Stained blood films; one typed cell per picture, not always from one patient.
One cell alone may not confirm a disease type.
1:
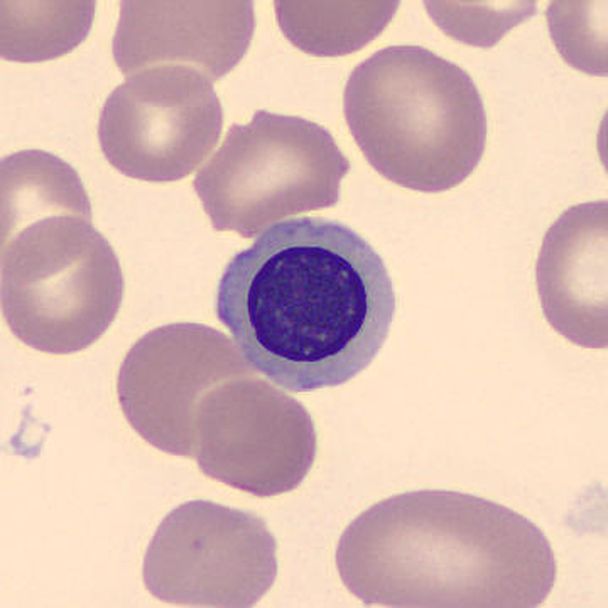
Erythroblast.
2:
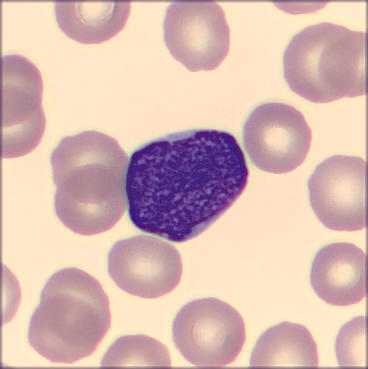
Lymphoblast.